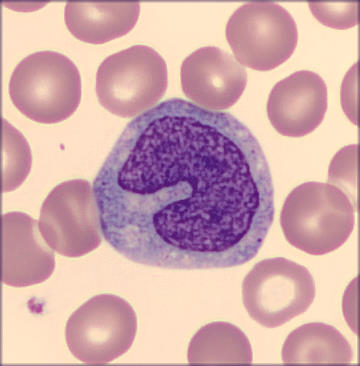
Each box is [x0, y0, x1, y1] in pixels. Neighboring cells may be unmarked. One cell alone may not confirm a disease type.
Peripheral blood smear.
[91, 96, 277, 272]: monocyte